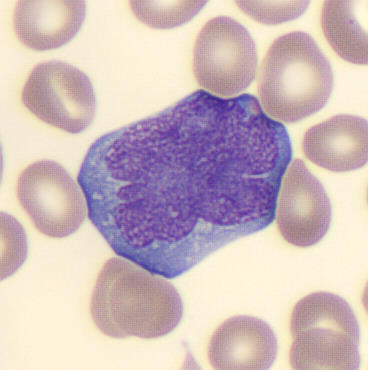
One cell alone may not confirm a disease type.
Peripheral blood smear.
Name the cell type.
The cell is an undifferentiated blast.